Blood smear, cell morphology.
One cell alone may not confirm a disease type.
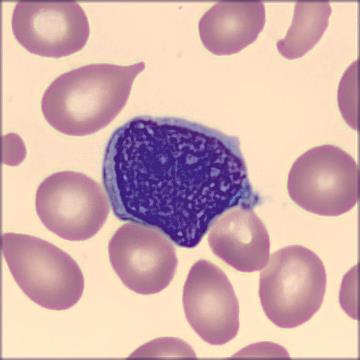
The cell is an undifferentiated blast.